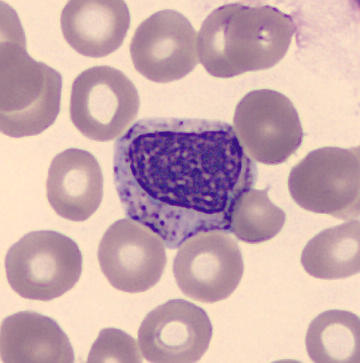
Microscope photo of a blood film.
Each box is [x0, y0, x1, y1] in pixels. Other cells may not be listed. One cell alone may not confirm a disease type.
Myelocyte: [110, 112, 255, 250]